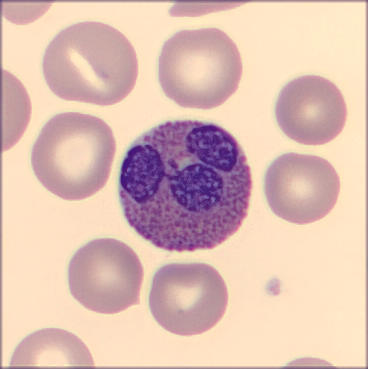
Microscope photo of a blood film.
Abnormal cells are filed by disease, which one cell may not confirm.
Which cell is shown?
This is an eosinophil.